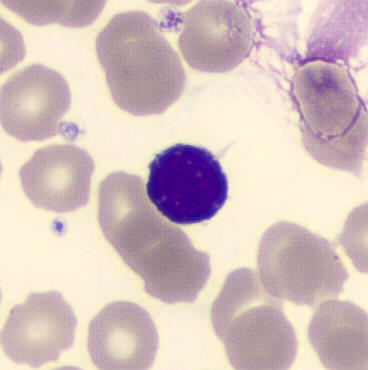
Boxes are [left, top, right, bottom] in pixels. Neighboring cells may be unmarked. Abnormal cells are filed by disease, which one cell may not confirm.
Blood smear, cell morphology.
Chronic lymphocytic leukemia cell: [143, 140, 231, 225]